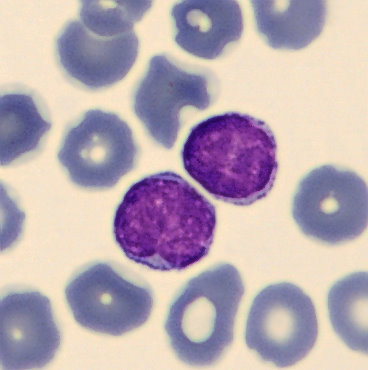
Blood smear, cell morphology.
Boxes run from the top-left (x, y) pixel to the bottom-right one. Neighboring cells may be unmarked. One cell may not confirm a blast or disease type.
(111, 169) to (218, 273): chronic lymphocytic leukemia cell
(181, 109) to (279, 205): chronic lymphocytic leukemia cell